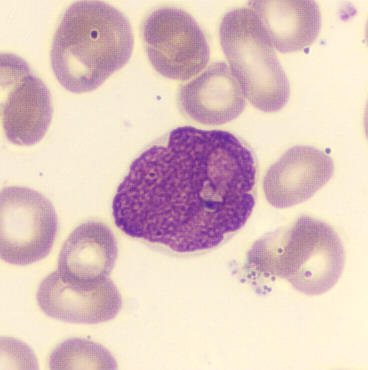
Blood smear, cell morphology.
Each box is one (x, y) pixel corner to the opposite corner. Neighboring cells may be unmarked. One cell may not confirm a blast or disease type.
(107, 122) to (260, 260): lymphoblast